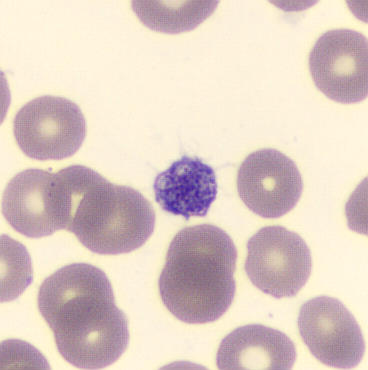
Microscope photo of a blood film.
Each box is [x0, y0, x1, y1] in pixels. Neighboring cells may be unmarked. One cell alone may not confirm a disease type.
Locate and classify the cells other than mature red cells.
Giant platelet: [143, 142, 228, 221]